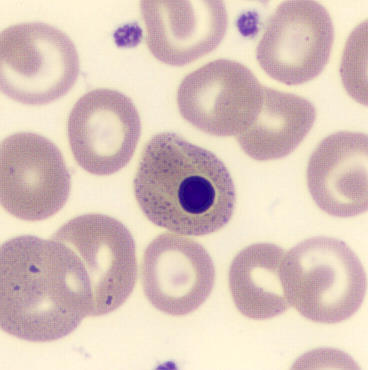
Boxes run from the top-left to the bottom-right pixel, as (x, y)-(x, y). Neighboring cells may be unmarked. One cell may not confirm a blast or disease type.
Blood smear, cell morphology.
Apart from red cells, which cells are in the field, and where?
Erythroblast: (133, 131)-(237, 237)